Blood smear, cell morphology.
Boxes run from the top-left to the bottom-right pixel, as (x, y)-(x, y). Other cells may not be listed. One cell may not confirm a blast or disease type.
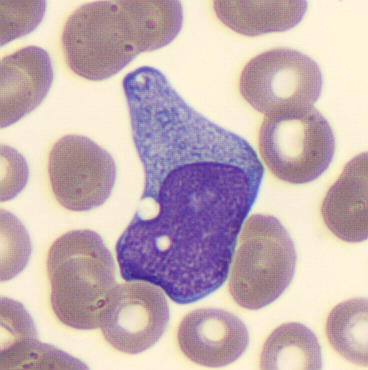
Myeloblast: (55, 67)-(307, 287)